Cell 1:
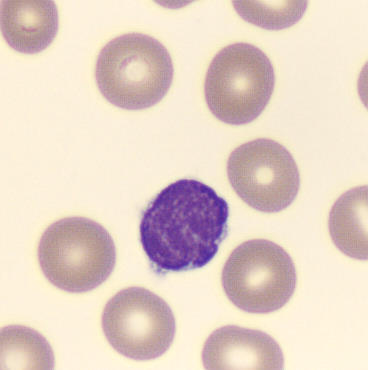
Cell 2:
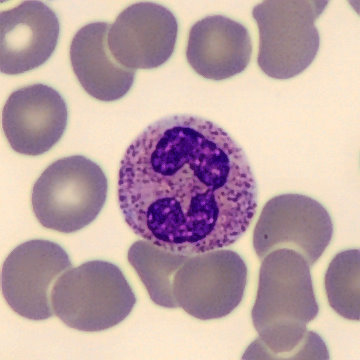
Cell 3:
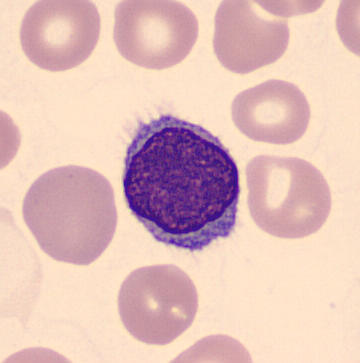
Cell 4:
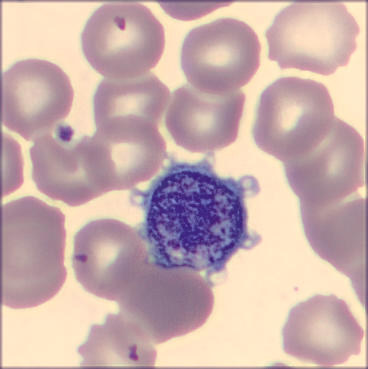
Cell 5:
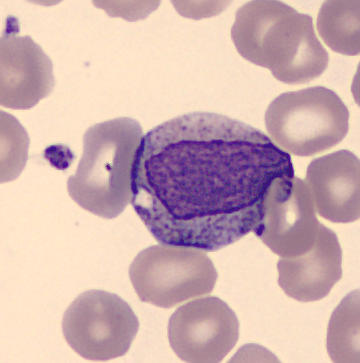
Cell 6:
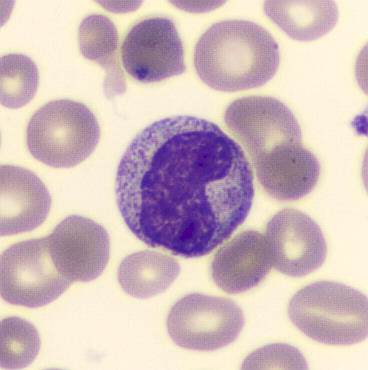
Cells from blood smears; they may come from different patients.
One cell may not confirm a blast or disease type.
Cell 1: follicular lymphoma cell
Cell 2: neutrophil
Cell 3: marginal zone lymphoma cell
Cell 4: giant platelet
Cell 5: myelocyte
Cell 6: metamyelocyte